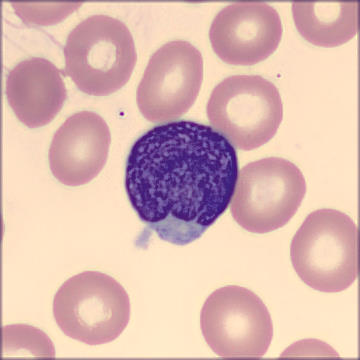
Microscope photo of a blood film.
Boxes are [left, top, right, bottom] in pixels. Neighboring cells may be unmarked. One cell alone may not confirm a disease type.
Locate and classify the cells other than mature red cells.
Undifferentiated blast: [122, 118, 240, 245]